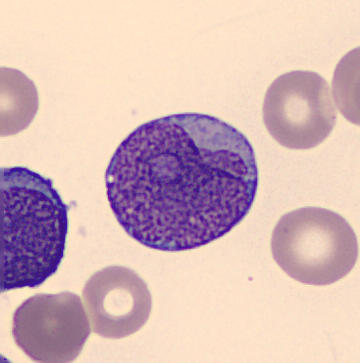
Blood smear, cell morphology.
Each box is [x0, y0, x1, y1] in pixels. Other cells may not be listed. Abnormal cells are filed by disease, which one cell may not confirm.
Myeloblast: [101, 111, 261, 255]